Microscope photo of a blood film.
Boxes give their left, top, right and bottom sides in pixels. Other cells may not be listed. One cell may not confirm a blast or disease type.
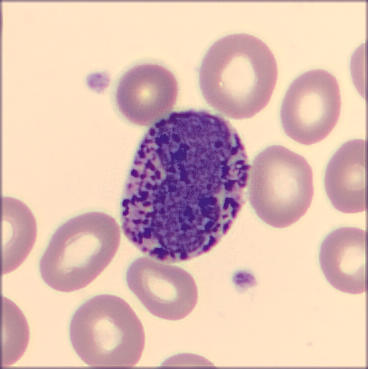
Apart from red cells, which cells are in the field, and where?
Basophil: left=117, top=109, right=249, bottom=262